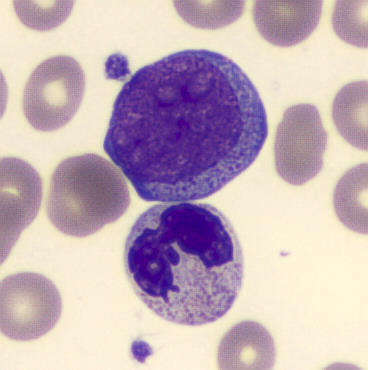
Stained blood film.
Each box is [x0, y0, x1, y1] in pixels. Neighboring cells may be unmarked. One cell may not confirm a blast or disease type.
[105, 46, 272, 203]: promyelocyte
[122, 199, 247, 329]: neutrophil